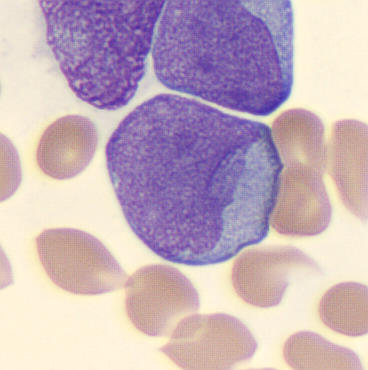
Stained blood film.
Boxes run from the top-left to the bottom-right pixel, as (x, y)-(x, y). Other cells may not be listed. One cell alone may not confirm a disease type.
Myeloblast: (105, 93)-(282, 268)
Myeloblast: (145, 0)-(300, 104)